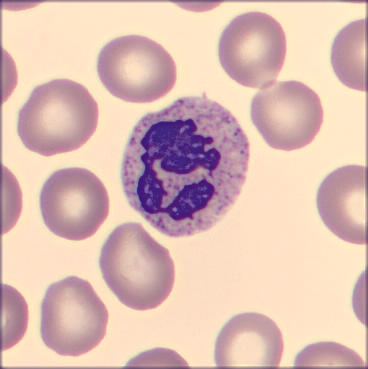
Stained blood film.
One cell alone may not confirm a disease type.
The cell is a neutrophil.